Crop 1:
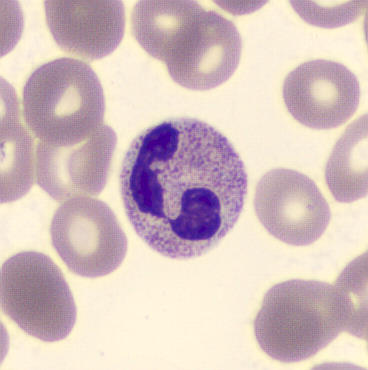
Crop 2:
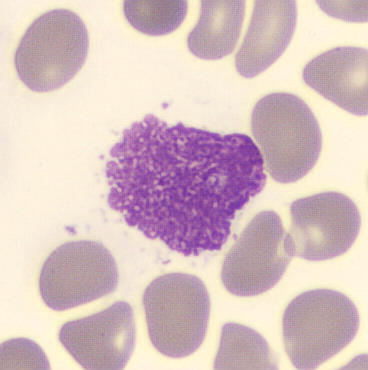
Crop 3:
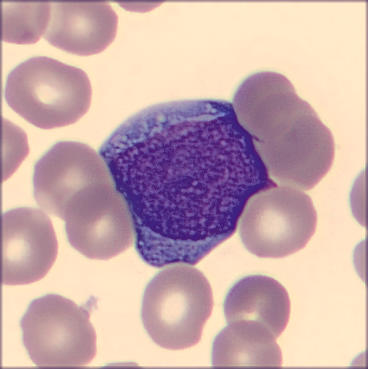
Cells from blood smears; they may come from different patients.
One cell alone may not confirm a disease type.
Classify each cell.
Crop 1: neutrophil
Crop 2: lysed cell
Crop 3: myeloblast